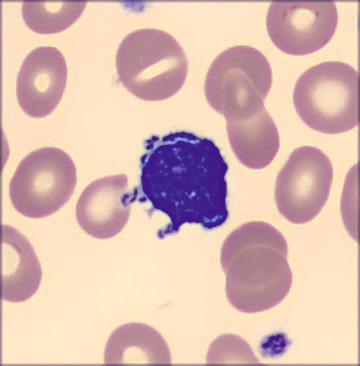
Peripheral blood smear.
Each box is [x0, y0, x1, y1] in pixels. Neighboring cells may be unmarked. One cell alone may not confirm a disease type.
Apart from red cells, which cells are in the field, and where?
Lymphocyte: [137, 125, 230, 234]